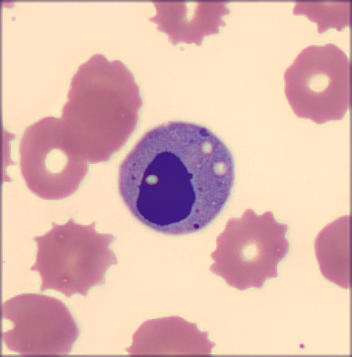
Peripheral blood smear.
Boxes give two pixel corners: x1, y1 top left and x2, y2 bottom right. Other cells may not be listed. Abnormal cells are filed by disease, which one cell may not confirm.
Erythroblast: x1=118 y1=119 x2=236 y2=236